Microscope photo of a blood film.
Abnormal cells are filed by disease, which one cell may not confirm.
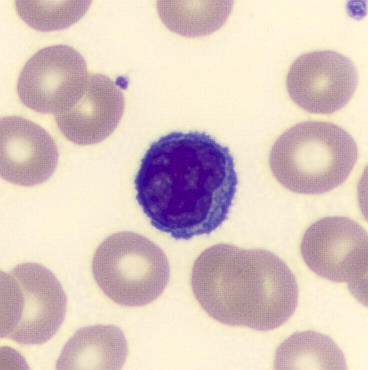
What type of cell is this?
The cell is a lymphocyte.